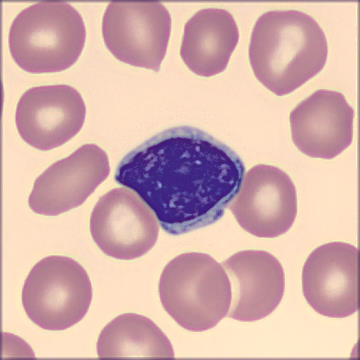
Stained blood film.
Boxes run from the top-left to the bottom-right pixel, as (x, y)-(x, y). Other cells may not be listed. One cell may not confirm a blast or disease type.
(116, 122)-(245, 236): chronic lymphocytic leukemia cell